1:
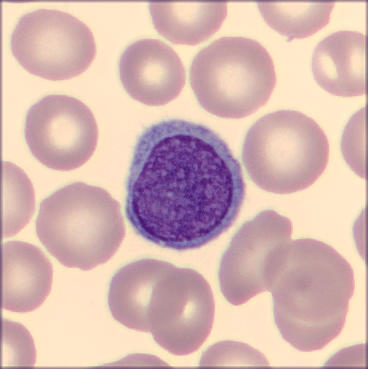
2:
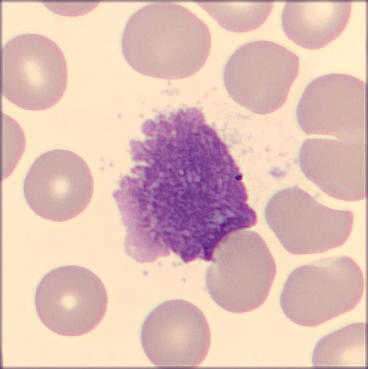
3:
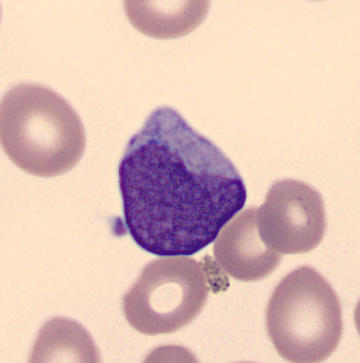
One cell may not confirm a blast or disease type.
Stained blood films; one typed cell per picture, not always from one patient.
1: lymphocyte
2: lysed cell
3: monoblast